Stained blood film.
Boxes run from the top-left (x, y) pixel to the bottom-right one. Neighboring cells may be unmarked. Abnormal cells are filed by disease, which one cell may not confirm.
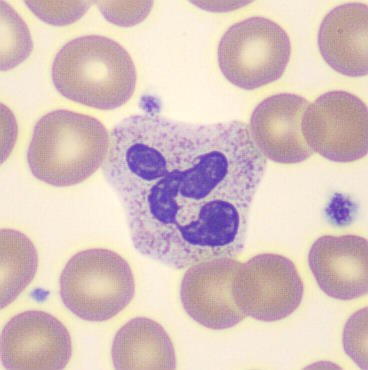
Neutrophil: (100, 112) to (268, 272)